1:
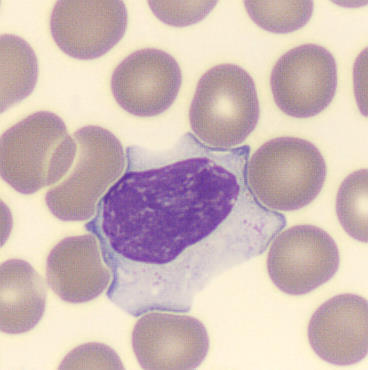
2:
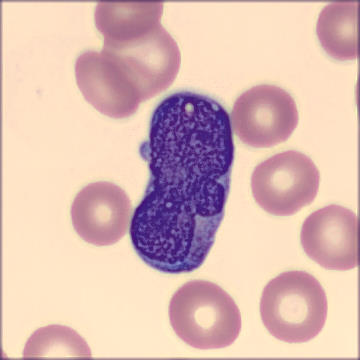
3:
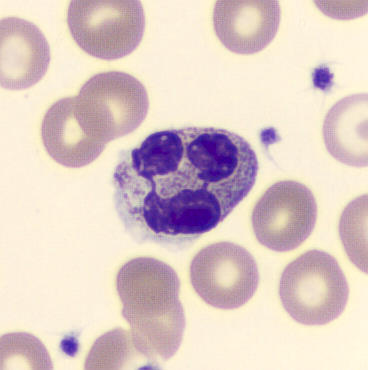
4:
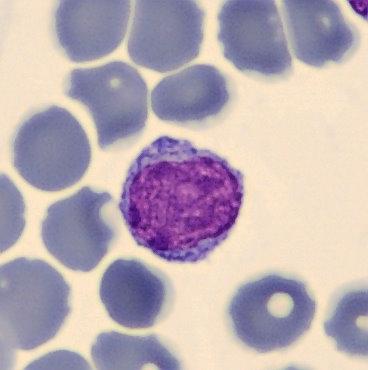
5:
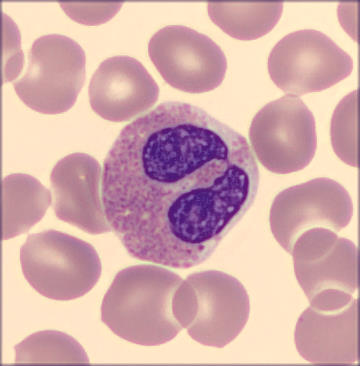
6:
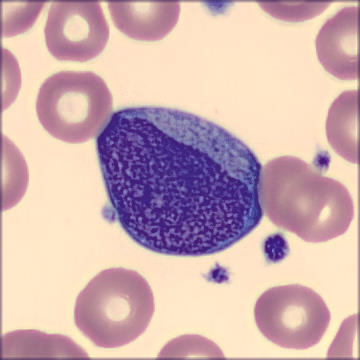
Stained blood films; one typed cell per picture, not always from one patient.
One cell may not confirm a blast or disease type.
1: large granular lymphocyte
2: acute promyelocytic leukemia (AML-M3) cell
3: neutrophil
4: chronic lymphocytic leukemia cell
5: eosinophil
6: myeloblast